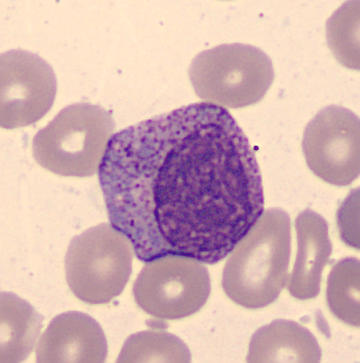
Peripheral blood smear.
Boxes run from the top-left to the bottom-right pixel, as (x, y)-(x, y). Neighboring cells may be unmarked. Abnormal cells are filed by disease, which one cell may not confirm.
Promyelocyte: (95, 101)-(265, 267)